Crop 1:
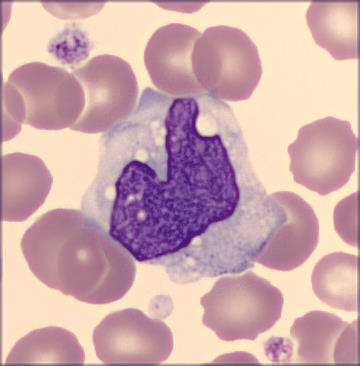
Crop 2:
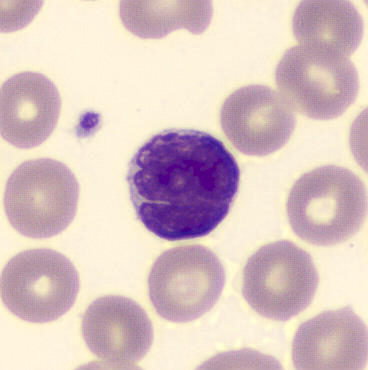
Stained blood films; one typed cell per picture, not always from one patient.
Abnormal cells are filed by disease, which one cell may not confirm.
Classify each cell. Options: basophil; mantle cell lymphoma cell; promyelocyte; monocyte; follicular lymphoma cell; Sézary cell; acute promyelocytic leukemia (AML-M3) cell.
Crop 1: monocyte
Crop 2: follicular lymphoma cell